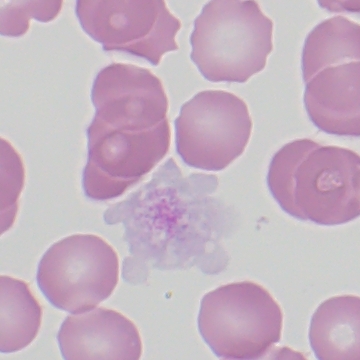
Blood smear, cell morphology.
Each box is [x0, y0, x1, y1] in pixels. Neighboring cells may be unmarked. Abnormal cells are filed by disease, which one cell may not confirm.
Giant platelet: [106, 159, 239, 279]